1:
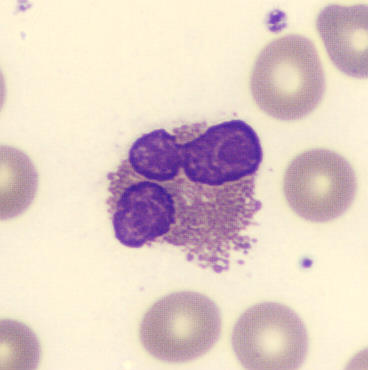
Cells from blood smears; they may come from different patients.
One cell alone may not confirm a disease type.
Eosinophil.
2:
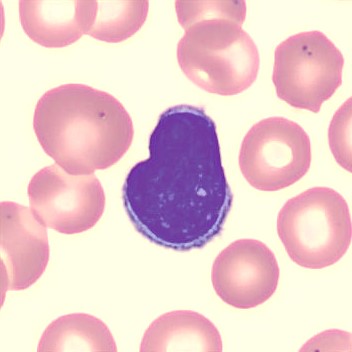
Sézary cell.